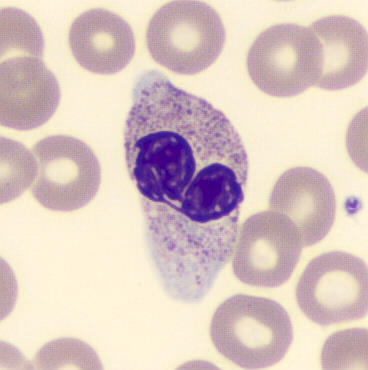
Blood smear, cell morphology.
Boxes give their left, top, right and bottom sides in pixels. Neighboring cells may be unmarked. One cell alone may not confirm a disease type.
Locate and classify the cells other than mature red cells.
Neutrophil: left=123, top=66, right=251, bottom=310